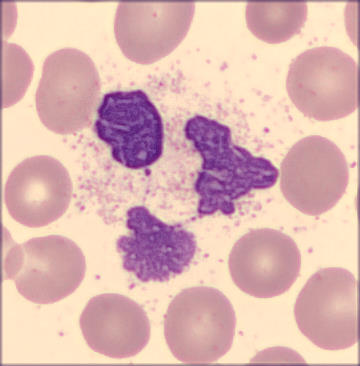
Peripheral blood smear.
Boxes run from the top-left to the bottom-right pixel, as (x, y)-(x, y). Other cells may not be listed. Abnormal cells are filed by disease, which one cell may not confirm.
Lysed cell: (63, 81)-(283, 285)